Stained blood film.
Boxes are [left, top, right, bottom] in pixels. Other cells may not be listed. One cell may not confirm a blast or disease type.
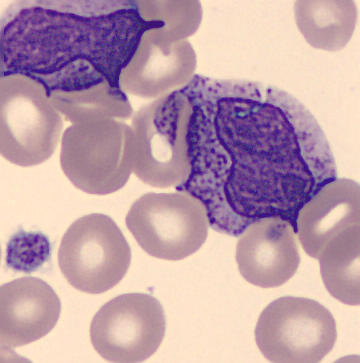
[139, 72, 336, 237]: promyelocyte